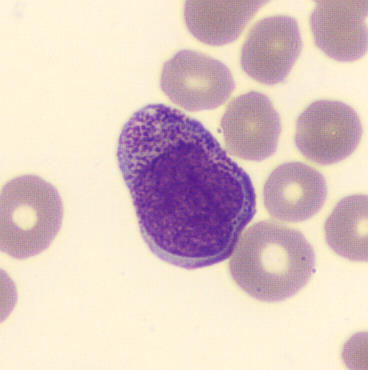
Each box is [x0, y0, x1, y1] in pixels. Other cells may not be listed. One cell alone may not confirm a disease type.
Microscope photo of a blood film.
Acute promyelocytic leukemia (AML-M3) cell: [113, 103, 258, 271]